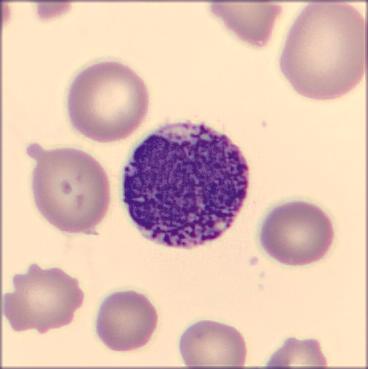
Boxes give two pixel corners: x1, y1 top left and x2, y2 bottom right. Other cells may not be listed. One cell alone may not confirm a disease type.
Blood smear, cell morphology.
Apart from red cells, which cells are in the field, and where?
Basophil: x1=120 y1=118 x2=251 y2=249